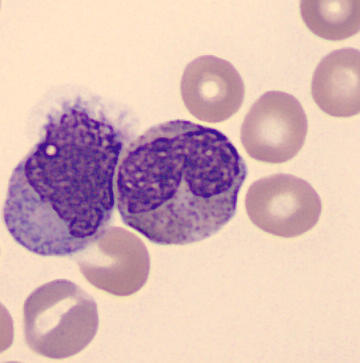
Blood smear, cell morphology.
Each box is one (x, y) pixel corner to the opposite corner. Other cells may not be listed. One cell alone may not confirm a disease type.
Metamyelocyte: (115, 117) to (248, 246)